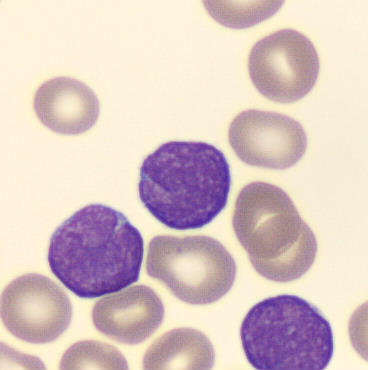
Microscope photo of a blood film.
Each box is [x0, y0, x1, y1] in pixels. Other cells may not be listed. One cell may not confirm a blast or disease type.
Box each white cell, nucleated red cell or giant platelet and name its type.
Follicular lymphoma cell: [45, 200, 145, 298]
Follicular lymphoma cell: [134, 136, 232, 231]
Follicular lymphoma cell: [231, 297, 335, 362]
3 cells are marked: follicular lymphoma cell (3).